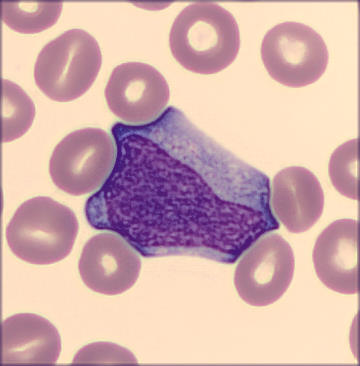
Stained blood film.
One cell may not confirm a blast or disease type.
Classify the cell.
This is a hyperbasophilic/activated lymphocyte.